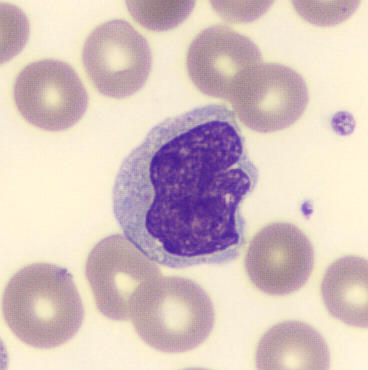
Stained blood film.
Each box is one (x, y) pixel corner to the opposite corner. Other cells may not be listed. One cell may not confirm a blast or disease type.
Monocyte: (111, 104) to (260, 270)